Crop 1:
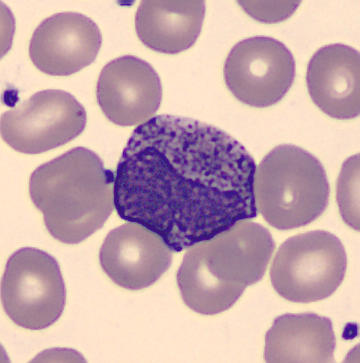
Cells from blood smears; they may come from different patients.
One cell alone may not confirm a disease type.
Myelocyte.
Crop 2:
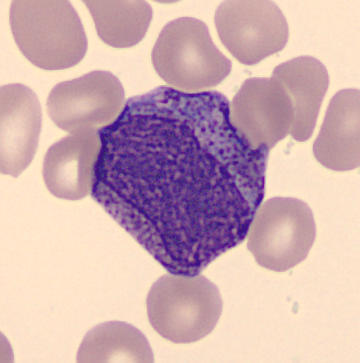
Promyelocyte.